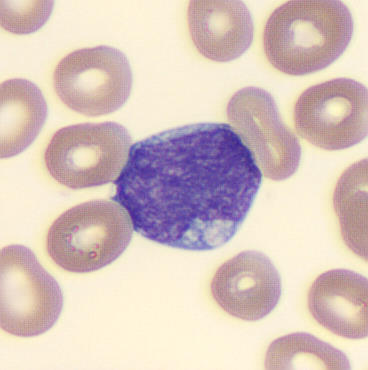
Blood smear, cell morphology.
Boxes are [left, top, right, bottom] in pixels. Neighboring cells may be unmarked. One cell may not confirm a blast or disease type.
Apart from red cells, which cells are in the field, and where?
Undifferentiated blast: [112, 115, 265, 256]